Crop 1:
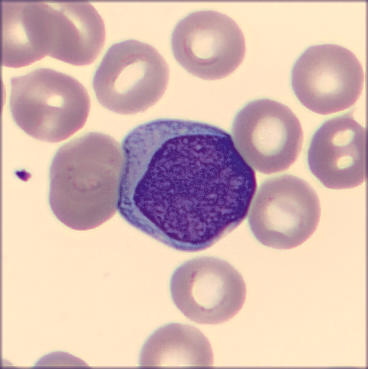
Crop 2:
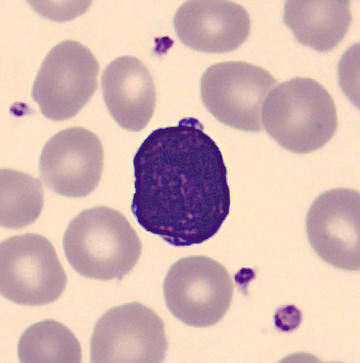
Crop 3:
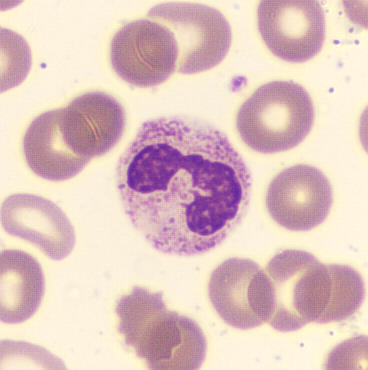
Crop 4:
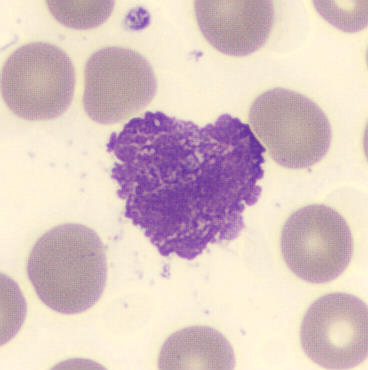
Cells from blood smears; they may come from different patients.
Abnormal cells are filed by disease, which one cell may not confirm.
Crop 1: lymphocyte
Crop 2: Sézary cell
Crop 3: neutrophil
Crop 4: lysed cell